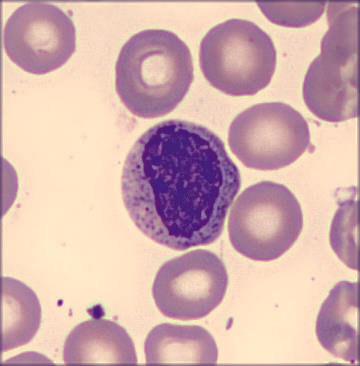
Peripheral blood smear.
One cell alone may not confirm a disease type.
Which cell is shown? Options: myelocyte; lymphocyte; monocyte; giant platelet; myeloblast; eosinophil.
The cell is a myelocyte.